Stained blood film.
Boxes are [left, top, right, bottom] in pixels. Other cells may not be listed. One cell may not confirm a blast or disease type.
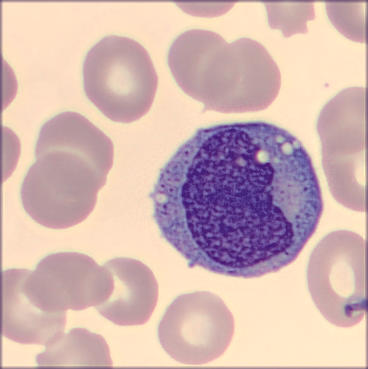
Monocyte: [148, 118, 324, 278]